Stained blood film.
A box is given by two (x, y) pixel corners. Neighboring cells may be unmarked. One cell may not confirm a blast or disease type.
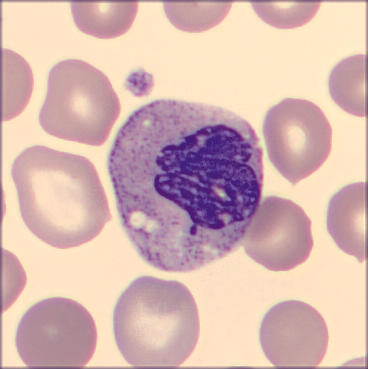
(106, 98)-(264, 274): neutrophil